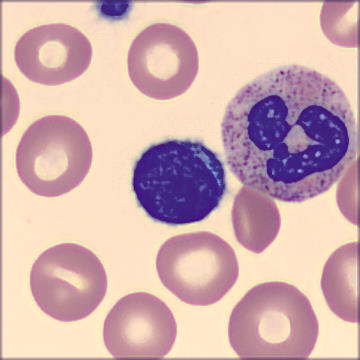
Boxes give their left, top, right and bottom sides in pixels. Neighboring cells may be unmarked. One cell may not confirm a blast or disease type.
Peripheral blood smear.
Chronic lymphocytic leukemia cell: left=130, top=134, right=226, bottom=226